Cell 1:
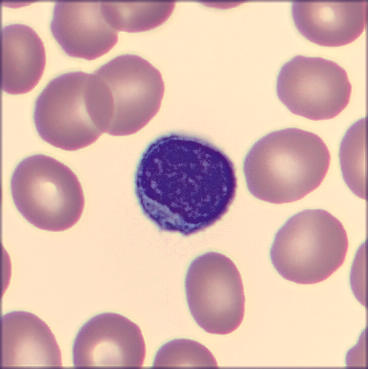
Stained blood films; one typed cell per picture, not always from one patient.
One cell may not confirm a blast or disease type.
Lymphocyte.
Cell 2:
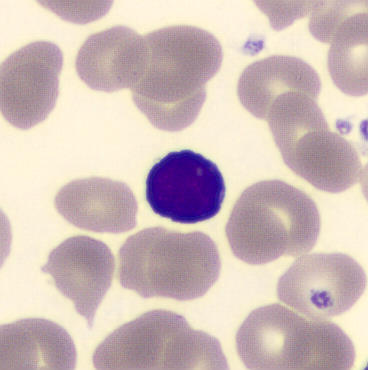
Chronic lymphocytic leukemia cell.
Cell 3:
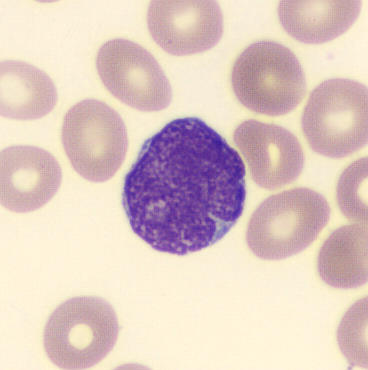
Mantle cell lymphoma cell.